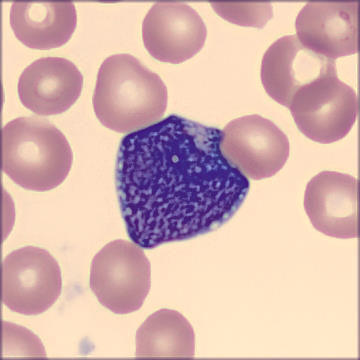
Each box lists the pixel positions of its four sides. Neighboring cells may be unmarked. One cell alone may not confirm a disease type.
Blood smear, cell morphology.
left=111, top=112, right=250, bottom=251: lymphoblast